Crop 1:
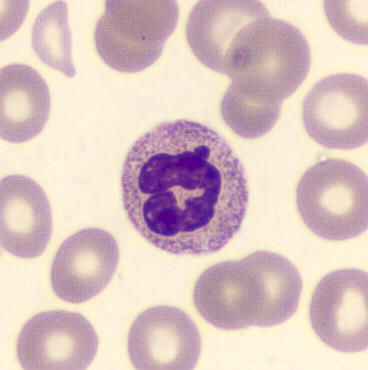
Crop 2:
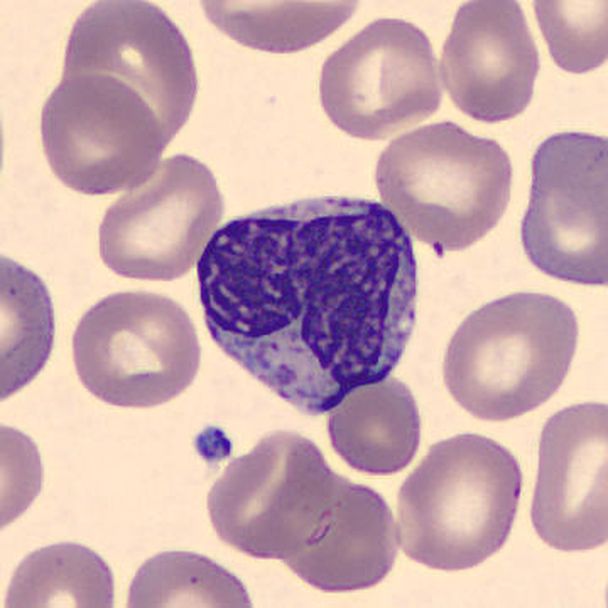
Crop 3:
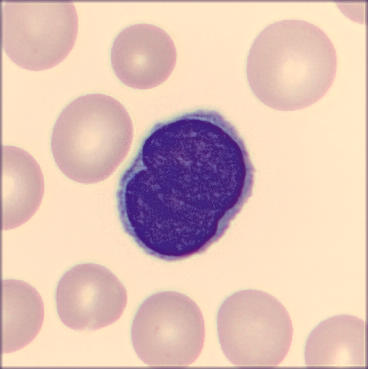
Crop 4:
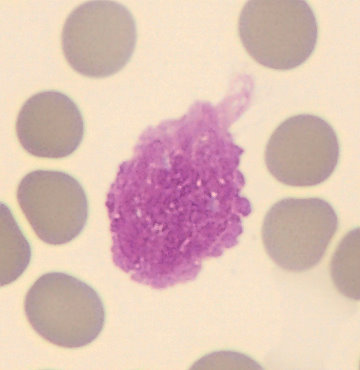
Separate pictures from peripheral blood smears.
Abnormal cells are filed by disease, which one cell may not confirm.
Crop 1: neutrophil
Crop 2: metamyelocyte
Crop 3: Sézary cell
Crop 4: lysed cell